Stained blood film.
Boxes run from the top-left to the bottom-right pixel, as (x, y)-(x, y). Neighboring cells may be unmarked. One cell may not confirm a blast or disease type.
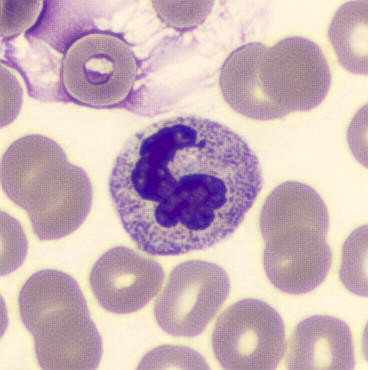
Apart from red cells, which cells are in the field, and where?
Acute promyelocytic leukemia (AML-M3) cell: (1, 0)-(209, 99)
Neutrophil: (106, 114)-(264, 259)